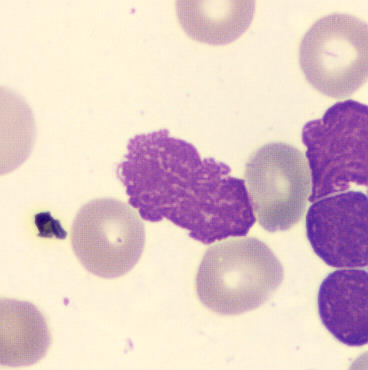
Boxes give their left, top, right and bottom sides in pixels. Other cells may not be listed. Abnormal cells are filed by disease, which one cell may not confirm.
Stained blood film.
Lysed cell: left=115, top=128, right=256, bottom=246